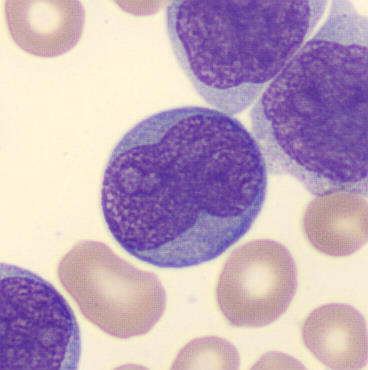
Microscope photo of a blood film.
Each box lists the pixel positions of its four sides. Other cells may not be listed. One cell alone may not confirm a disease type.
Monoblast: left=94, top=103, right=271, bottom=271
Monoblast: left=250, top=19, right=366, bottom=192